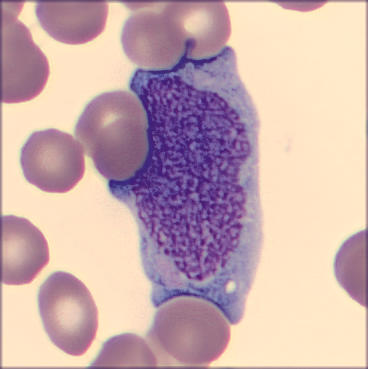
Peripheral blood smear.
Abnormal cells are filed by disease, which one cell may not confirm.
Lymphoblast.